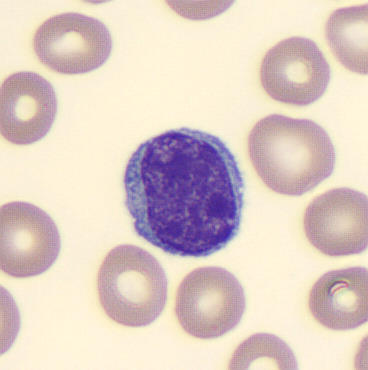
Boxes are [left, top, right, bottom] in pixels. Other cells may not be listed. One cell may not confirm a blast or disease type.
Blood smear, cell morphology.
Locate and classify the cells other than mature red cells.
Chronic lymphocytic leukemia cell: [120, 123, 249, 260]